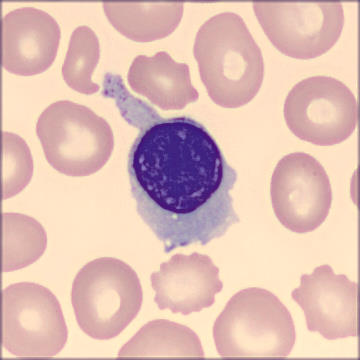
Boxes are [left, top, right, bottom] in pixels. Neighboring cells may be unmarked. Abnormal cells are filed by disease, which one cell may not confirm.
Stained blood film.
Large granular lymphocyte: [88, 69, 200, 204]